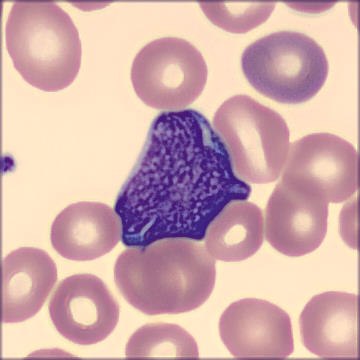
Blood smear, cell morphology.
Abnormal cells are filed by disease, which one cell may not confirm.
The cell is an undifferentiated blast.